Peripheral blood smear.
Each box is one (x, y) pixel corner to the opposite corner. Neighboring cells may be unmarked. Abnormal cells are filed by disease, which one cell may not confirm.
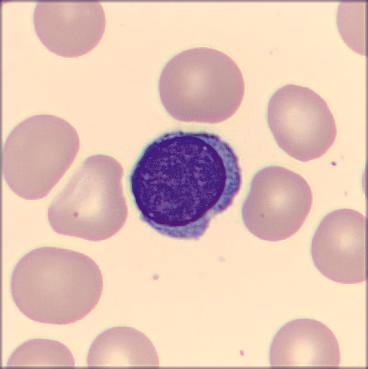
(128, 127) to (242, 240): chronic lymphocytic leukemia cell